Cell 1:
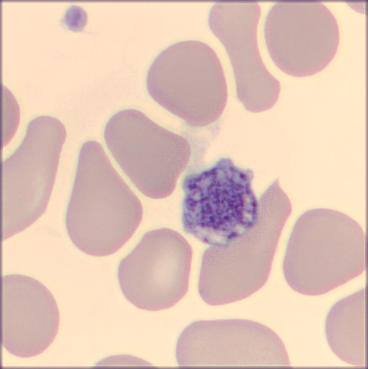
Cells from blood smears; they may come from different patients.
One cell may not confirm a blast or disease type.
Giant platelet.
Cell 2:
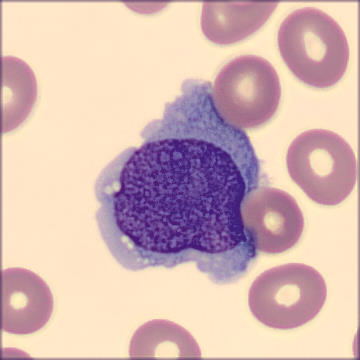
Acute promyelocytic leukemia (AML-M3) cell.
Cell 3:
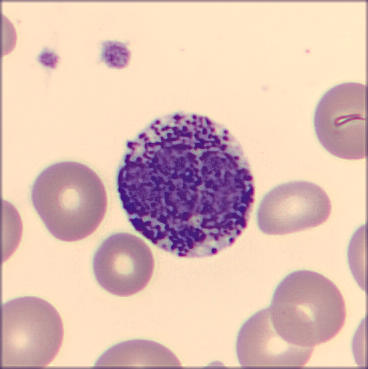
Basophil.
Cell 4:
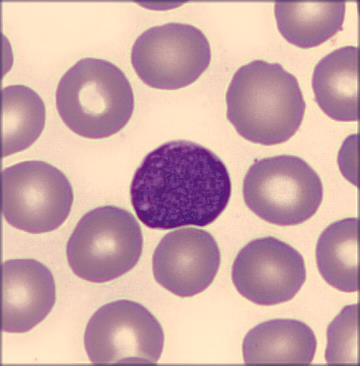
Follicular lymphoma cell.